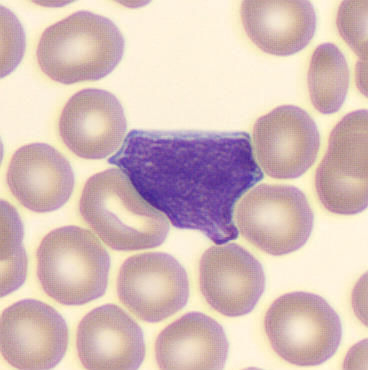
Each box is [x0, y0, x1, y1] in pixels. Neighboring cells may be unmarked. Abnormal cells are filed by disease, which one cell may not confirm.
Microscope photo of a blood film.
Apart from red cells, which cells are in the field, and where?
Lymphoblast: [109, 119, 265, 243]